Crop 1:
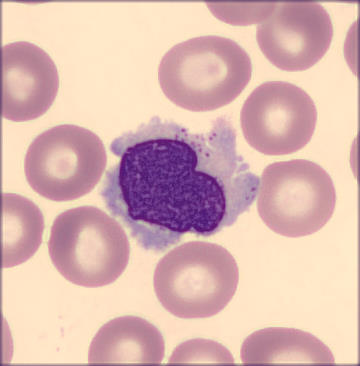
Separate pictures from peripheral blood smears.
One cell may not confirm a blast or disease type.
Large granular lymphocyte.
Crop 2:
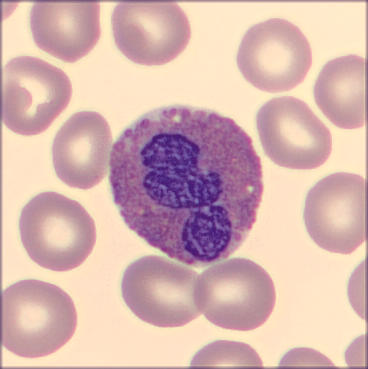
Eosinophil.
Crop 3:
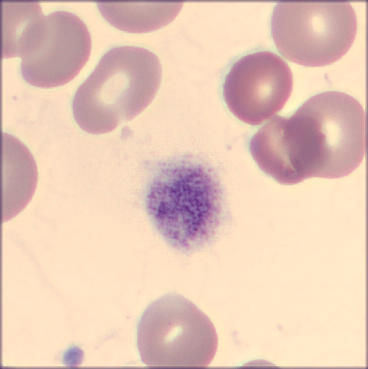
Giant platelet.
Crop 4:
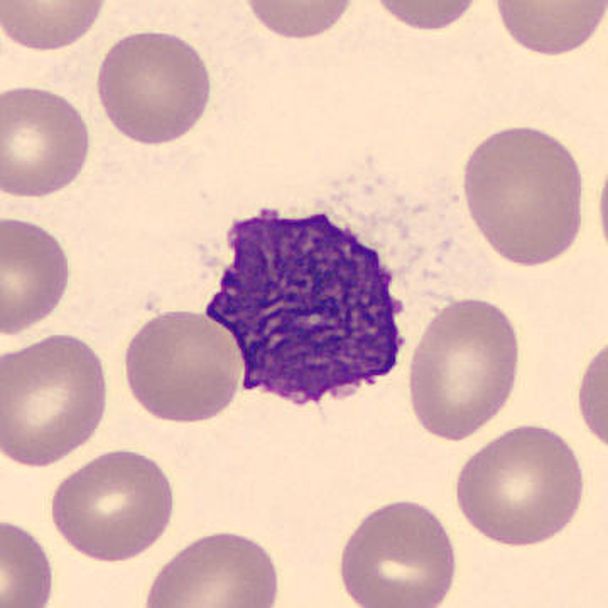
Lysed cell.